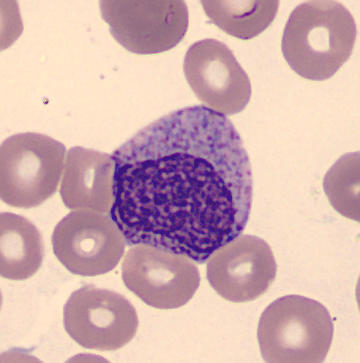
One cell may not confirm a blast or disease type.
Stained blood film.
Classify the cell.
Myelocyte.